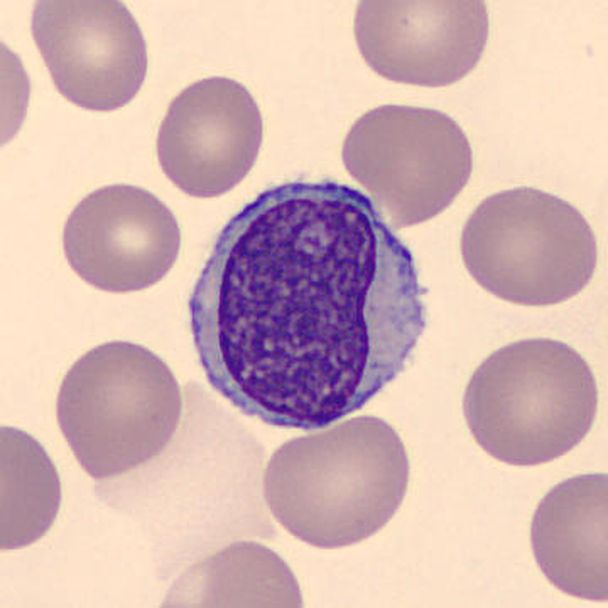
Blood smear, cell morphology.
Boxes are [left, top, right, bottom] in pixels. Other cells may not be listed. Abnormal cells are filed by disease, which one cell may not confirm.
Marginal zone lymphoma cell: [188, 176, 427, 432]